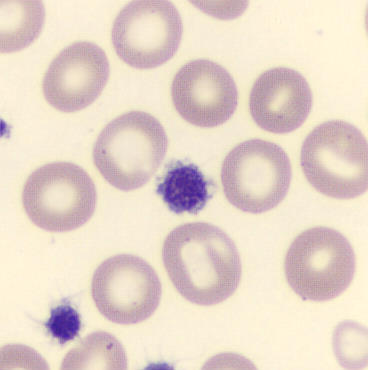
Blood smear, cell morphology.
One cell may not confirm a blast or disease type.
Giant platelet.